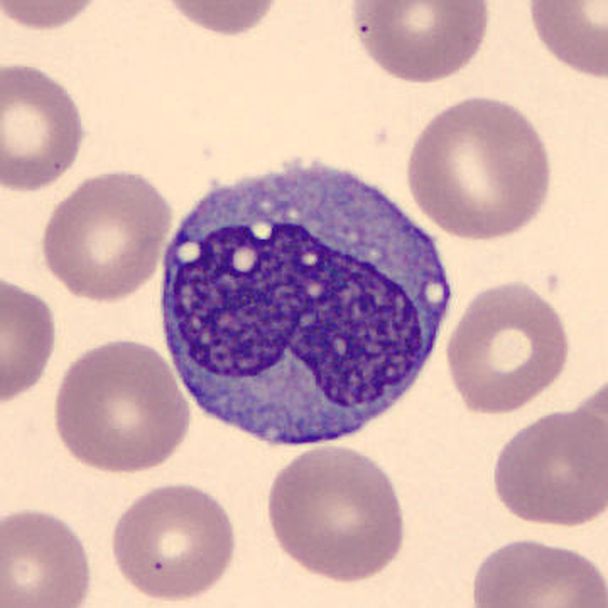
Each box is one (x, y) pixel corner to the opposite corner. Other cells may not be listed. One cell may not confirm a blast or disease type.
Peripheral blood smear.
(156, 160) to (454, 451): monocyte